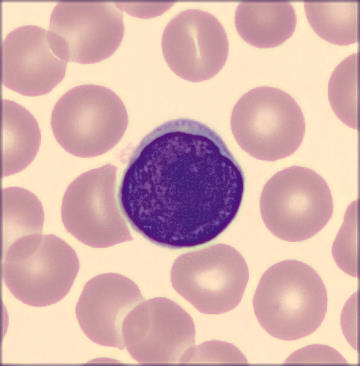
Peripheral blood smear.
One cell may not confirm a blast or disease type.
Sézary cell.